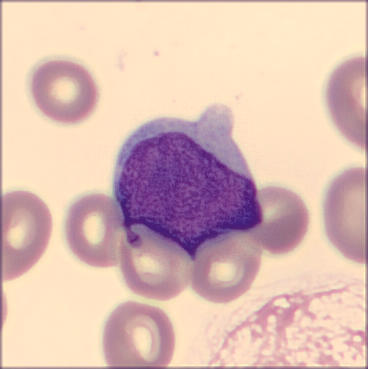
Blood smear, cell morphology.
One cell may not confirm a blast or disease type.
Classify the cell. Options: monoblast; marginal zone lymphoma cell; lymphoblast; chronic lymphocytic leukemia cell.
This is a lymphoblast.